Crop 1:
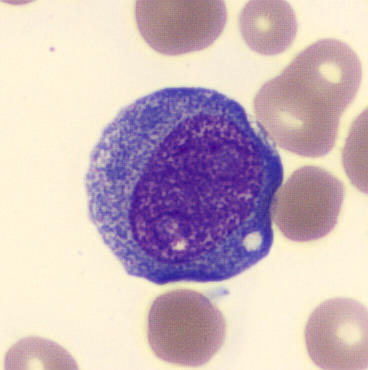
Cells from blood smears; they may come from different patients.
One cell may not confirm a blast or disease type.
Monoblast.
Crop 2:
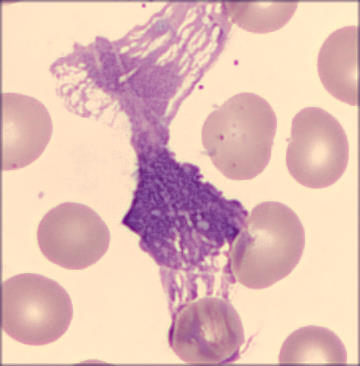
Lysed cell.